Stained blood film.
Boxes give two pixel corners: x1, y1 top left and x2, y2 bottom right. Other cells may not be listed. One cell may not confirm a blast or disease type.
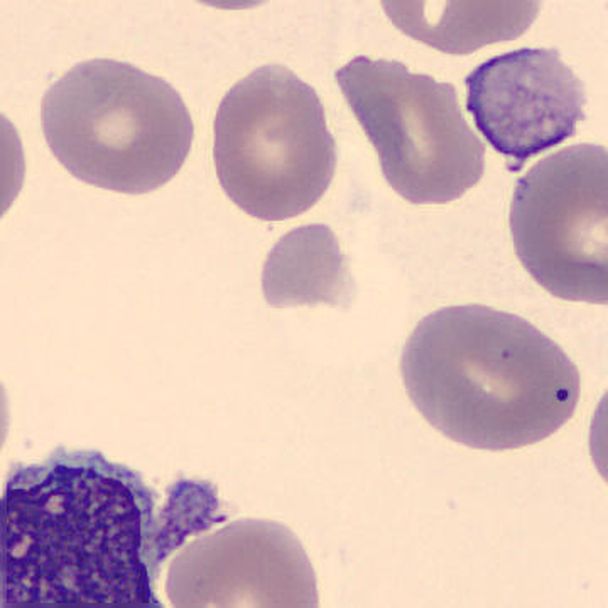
x1=1 y1=443 x2=161 y2=607: lymphocyte